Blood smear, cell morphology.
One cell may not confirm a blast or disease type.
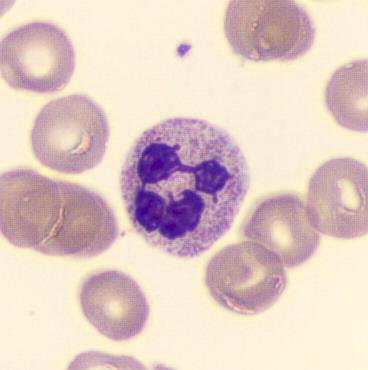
Neutrophil.